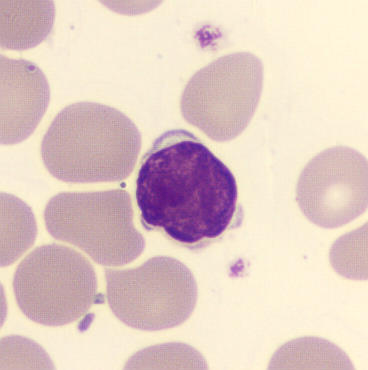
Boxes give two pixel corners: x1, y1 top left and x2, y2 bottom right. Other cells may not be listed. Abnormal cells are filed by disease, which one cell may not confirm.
Peripheral blood smear.
x1=133 y1=127 x2=241 y2=250: Sézary cell